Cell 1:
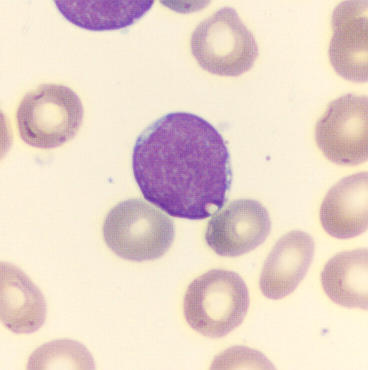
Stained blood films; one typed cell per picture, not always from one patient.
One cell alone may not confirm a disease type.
Lymphoblast.
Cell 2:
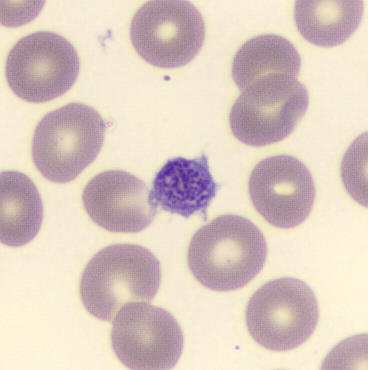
Giant platelet.